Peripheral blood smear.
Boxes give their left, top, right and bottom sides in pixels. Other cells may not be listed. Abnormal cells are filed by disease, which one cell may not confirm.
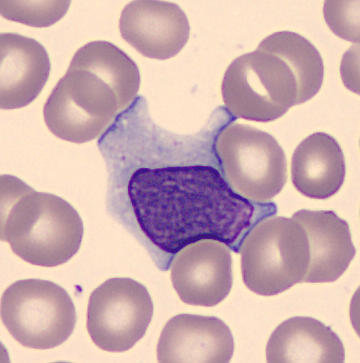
Hyperbasophilic/activated lymphocyte: left=96, top=101, right=266, bottom=274